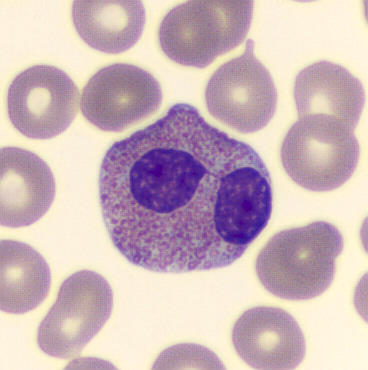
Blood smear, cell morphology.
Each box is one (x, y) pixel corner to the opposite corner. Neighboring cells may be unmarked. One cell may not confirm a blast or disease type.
Eosinophil: (93, 101) to (277, 276)